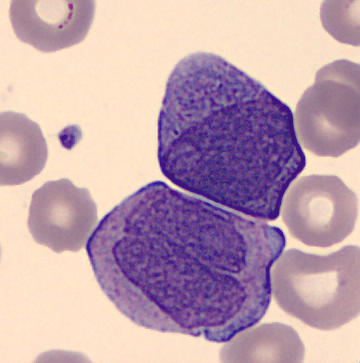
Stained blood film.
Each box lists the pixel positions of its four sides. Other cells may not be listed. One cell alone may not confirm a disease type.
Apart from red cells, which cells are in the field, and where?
Acute promyelocytic leukemia (AML-M3) cell: left=84, top=177, right=283, bottom=343
Acute promyelocytic leukemia (AML-M3) cell: left=153, top=51, right=303, bottom=221